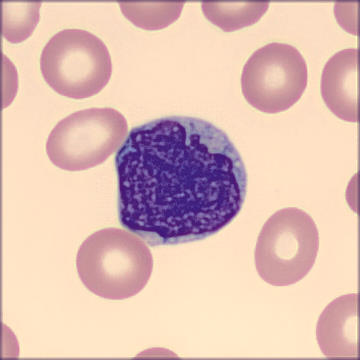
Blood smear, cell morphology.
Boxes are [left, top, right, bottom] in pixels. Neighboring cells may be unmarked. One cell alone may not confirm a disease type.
Undifferentiated blast: [113, 113, 250, 248]